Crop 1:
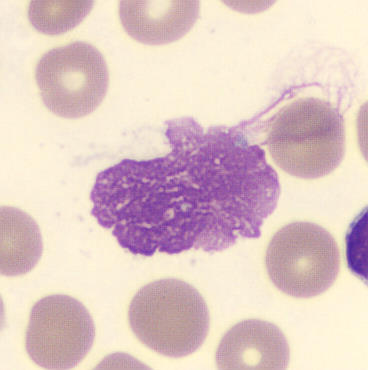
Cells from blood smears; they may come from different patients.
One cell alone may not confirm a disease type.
Lysed cell.
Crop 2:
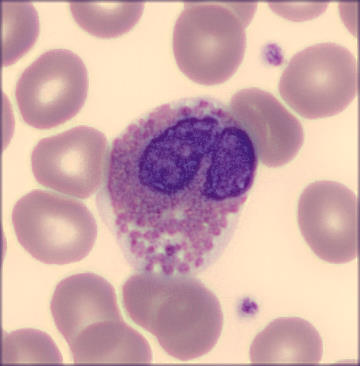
Eosinophil.
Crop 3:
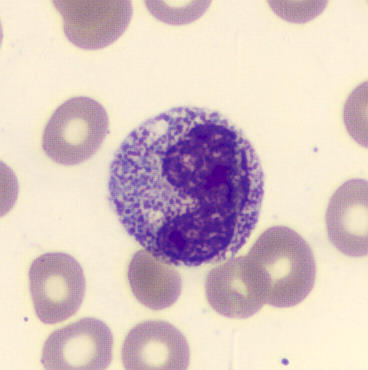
Metamyelocyte.